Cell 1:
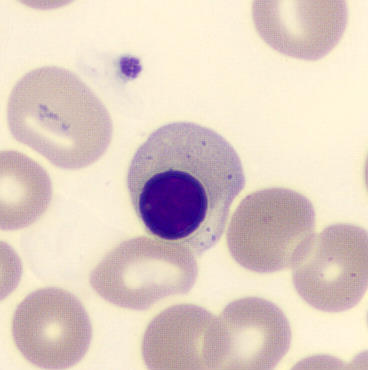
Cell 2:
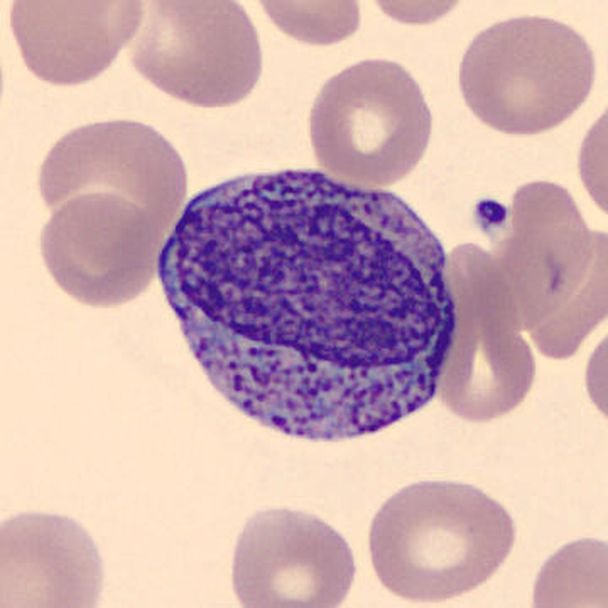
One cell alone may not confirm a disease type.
Separate pictures from peripheral blood smears.
Cell 1: erythroblast
Cell 2: myelocyte